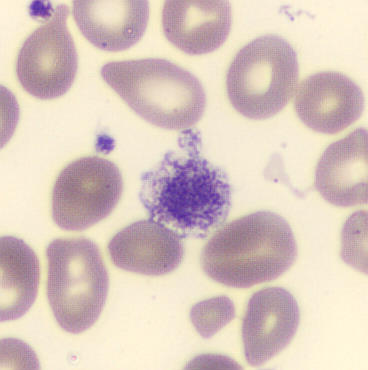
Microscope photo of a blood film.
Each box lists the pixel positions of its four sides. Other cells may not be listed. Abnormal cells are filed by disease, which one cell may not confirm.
Giant platelet: left=137, top=130, right=232, bottom=238